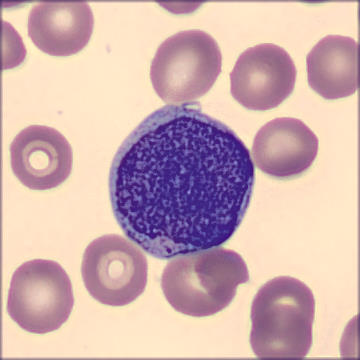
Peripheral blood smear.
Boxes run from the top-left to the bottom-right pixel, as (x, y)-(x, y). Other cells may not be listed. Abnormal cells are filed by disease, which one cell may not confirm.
(107, 102)-(257, 260): acute promyelocytic leukemia (AML-M3) cell